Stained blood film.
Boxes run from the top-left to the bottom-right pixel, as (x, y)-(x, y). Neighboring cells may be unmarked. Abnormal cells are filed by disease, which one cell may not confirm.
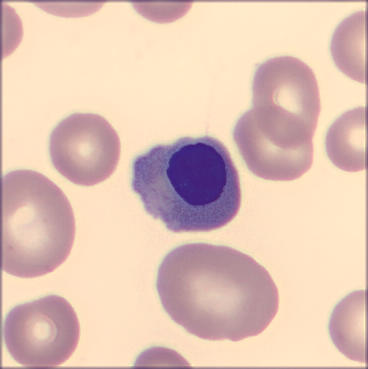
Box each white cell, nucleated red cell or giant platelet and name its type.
Erythroblast: (130, 133)-(241, 232)